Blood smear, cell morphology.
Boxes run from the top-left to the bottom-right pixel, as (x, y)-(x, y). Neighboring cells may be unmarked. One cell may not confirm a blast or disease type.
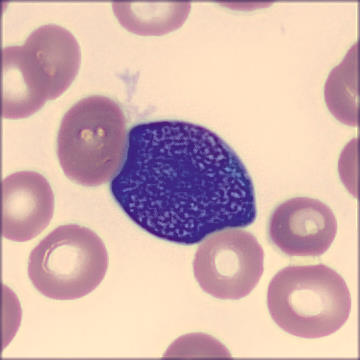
(107, 116)-(258, 247): undifferentiated blast